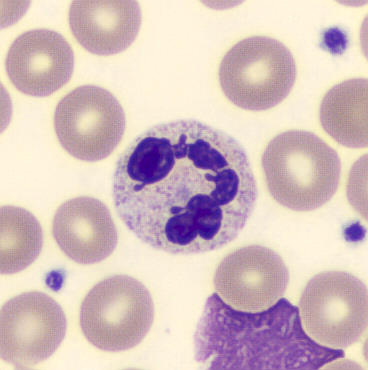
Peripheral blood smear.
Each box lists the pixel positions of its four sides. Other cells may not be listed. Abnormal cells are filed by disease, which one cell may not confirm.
Neutrophil: left=110, top=117, right=259, bottom=259
Lysed cell: left=171, top=282, right=333, bottom=370